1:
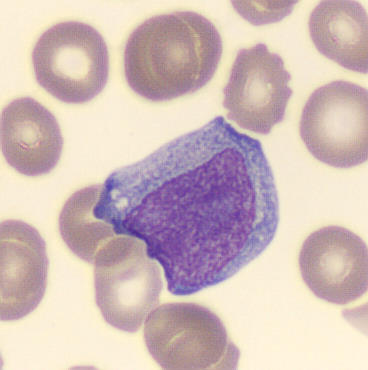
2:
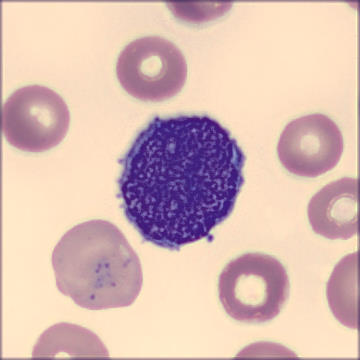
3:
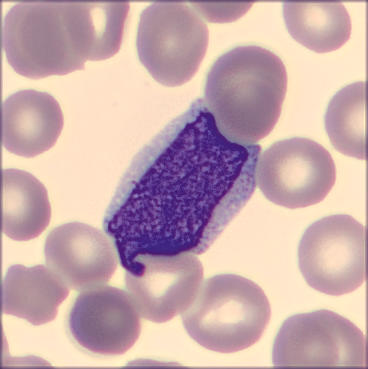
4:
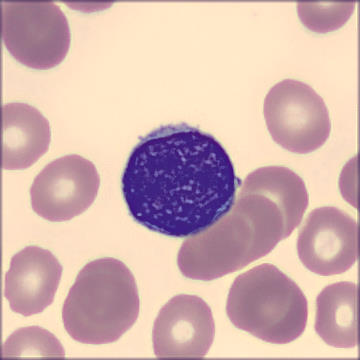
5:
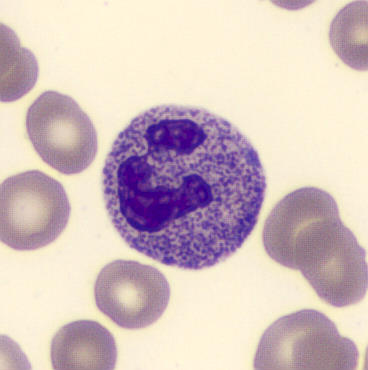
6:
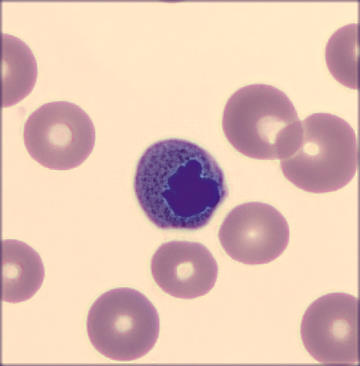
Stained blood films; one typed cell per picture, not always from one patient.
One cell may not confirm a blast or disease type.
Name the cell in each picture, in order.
1: undifferentiated blast
2: undifferentiated blast
3: myeloblast
4: undifferentiated blast
5: neutrophil
6: erythroblast